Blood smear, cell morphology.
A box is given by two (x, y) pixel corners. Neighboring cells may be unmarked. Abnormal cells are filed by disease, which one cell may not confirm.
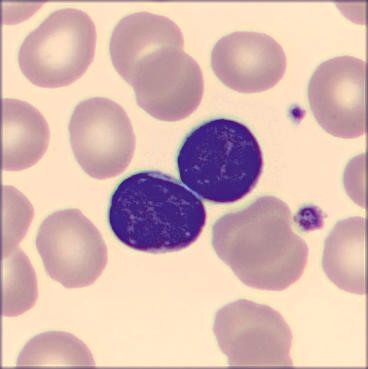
Chronic lymphocytic leukemia cell: (106, 169)-(205, 254)
Chronic lymphocytic leukemia cell: (174, 114)-(264, 202)